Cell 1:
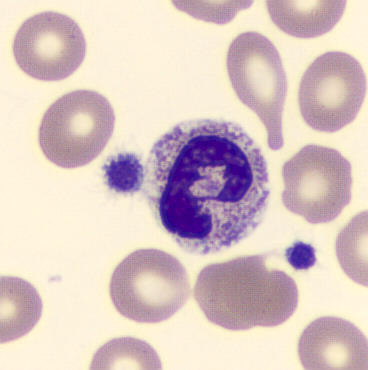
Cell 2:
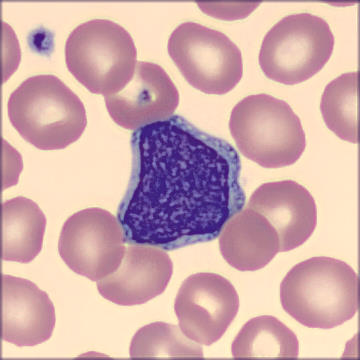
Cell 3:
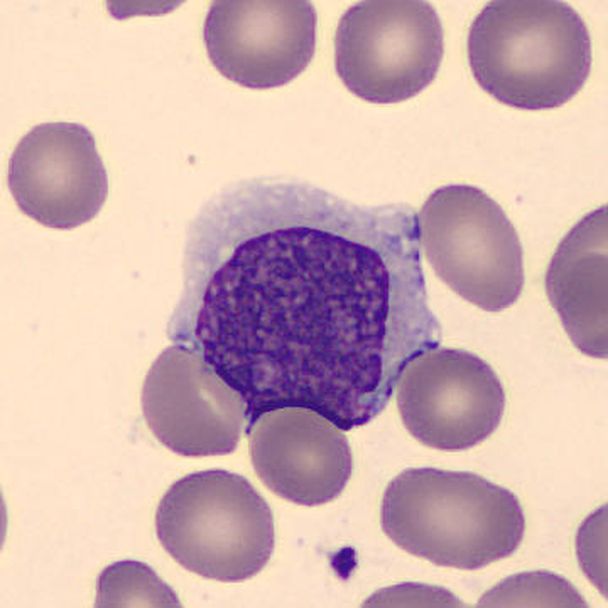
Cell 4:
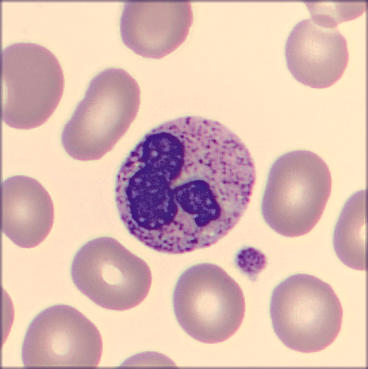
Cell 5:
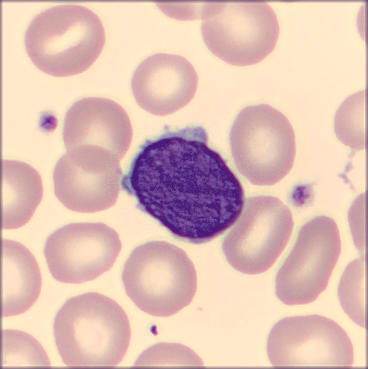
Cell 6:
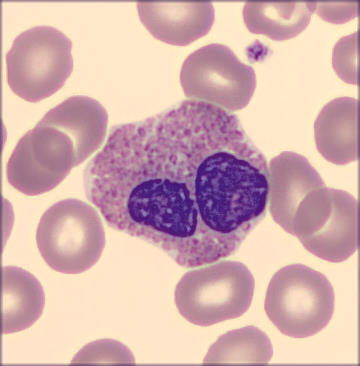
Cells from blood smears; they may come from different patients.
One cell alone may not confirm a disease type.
Cell 1: neutrophil
Cell 2: chronic lymphocytic leukemia cell
Cell 3: marginal zone lymphoma cell
Cell 4: neutrophil
Cell 5: Sézary cell
Cell 6: eosinophil